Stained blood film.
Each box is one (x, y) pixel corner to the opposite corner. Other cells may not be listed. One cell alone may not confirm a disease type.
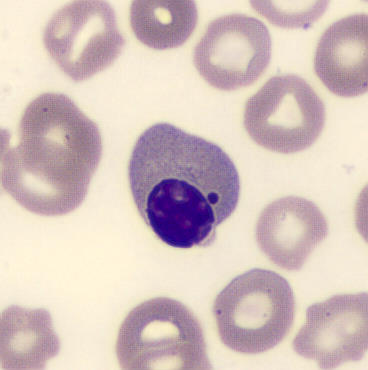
Erythroblast: (127, 121) to (242, 250)